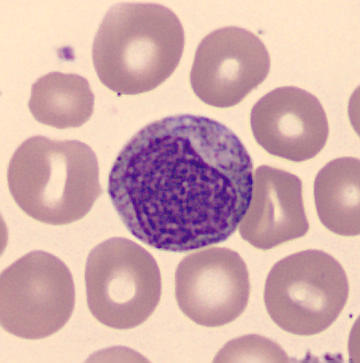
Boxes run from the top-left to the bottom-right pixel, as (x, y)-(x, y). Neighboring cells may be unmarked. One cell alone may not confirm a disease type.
Blood smear, cell morphology.
Myelocyte: (105, 113)-(254, 255)